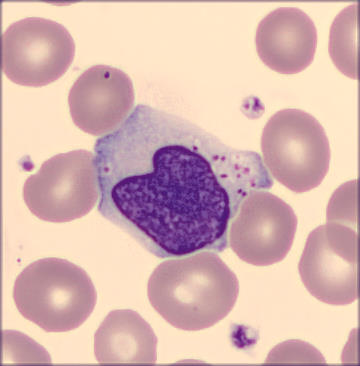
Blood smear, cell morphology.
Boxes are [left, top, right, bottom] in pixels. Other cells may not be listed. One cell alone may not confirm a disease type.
[91, 107, 244, 259]: large granular lymphocyte